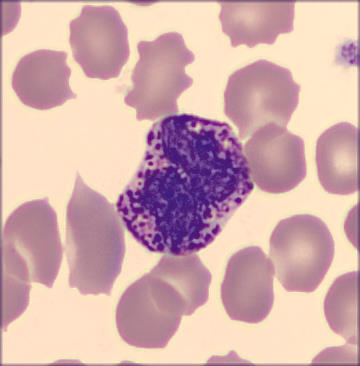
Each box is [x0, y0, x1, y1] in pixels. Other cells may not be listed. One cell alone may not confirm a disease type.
Stained blood film.
Basophil: [117, 111, 254, 257]